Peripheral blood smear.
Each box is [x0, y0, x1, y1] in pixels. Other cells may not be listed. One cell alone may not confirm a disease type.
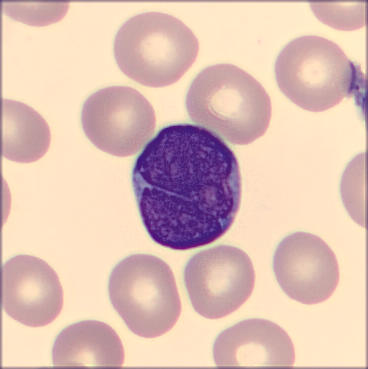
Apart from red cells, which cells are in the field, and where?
Lymphoblast: [129, 121, 243, 251]